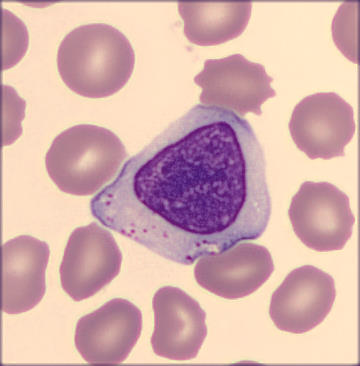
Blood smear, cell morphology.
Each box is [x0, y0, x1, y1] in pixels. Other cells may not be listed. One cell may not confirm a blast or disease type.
[90, 103, 271, 266]: large granular lymphocyte